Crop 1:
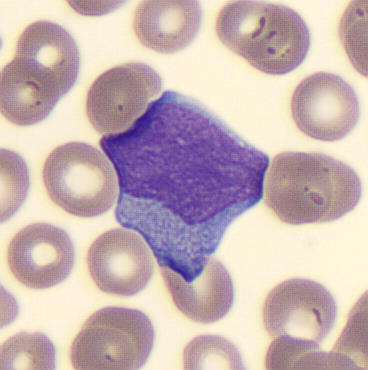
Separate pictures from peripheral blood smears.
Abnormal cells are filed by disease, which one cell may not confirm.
Myeloblast.
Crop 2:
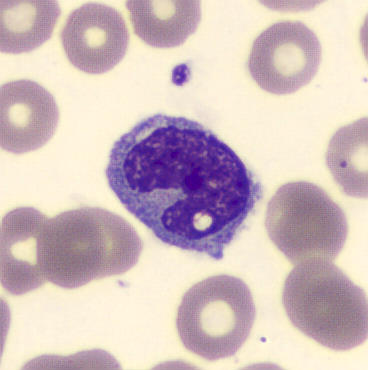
Monocyte.
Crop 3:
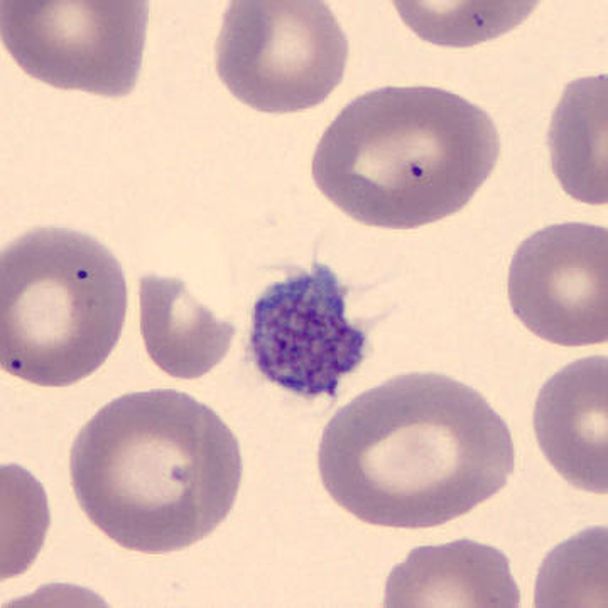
Giant platelet.
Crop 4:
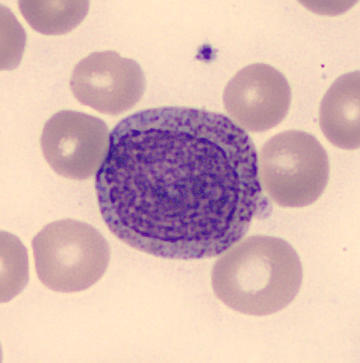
Myelocyte.
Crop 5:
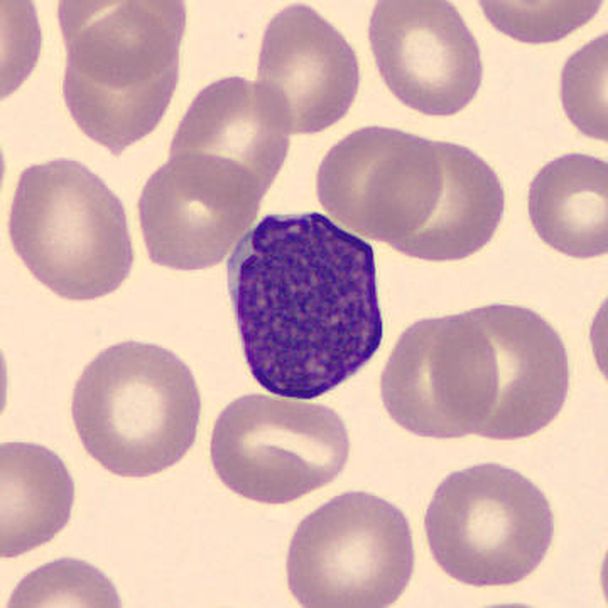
Follicular lymphoma cell.
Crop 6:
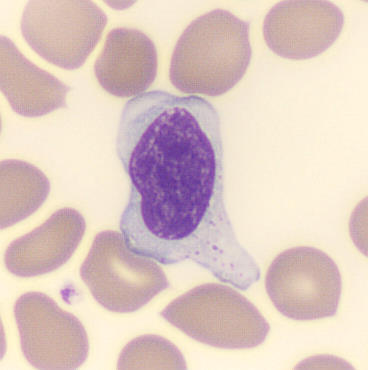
Large granular lymphocyte.